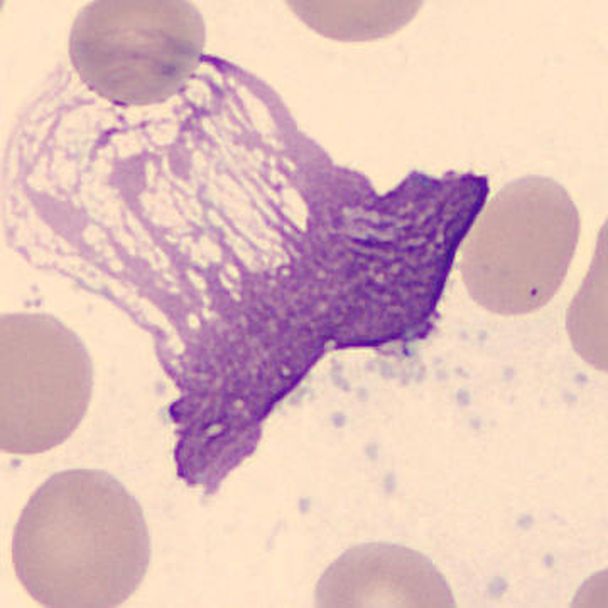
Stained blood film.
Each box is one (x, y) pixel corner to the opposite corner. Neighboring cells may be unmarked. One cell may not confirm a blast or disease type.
Lysed cell: (66, 38) to (495, 504)